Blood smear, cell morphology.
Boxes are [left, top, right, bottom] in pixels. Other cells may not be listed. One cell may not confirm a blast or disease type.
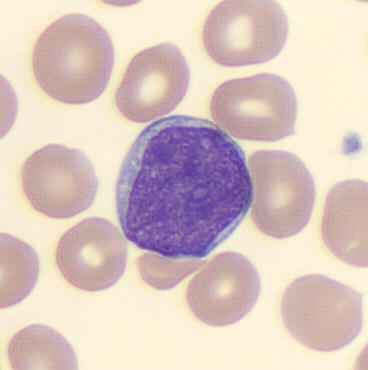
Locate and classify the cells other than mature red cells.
Mantle cell lymphoma cell: [113, 111, 256, 278]